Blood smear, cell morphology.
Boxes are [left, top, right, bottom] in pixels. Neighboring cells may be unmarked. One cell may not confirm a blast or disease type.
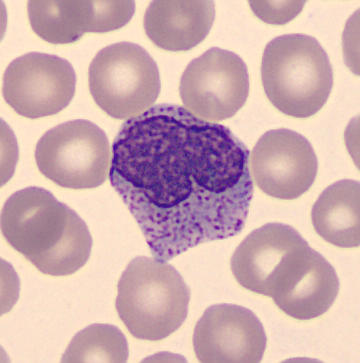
[107, 100, 254, 259]: metamyelocyte